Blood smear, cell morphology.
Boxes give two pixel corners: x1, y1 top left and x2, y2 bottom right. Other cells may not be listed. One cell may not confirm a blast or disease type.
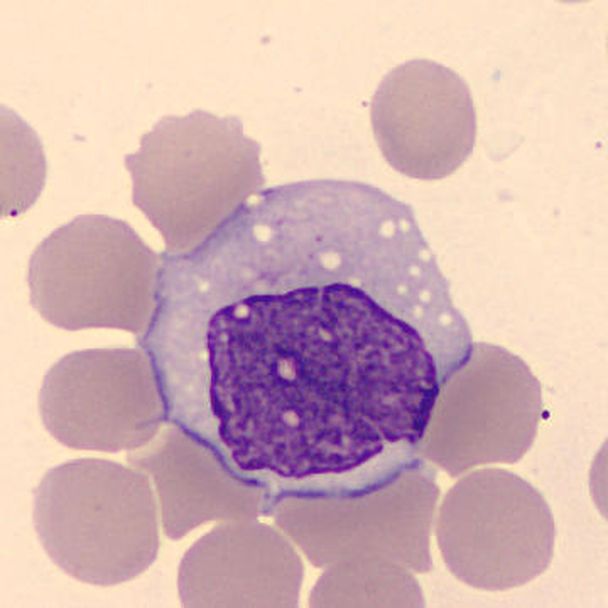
x1=142 y1=178 x2=469 y2=496: monocyte